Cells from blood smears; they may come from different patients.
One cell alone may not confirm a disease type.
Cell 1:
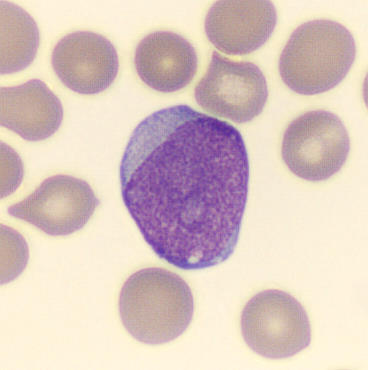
Undifferentiated blast.
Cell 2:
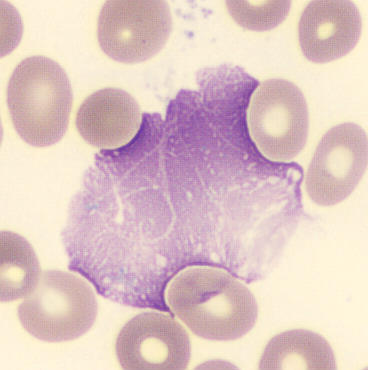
Lysed cell.